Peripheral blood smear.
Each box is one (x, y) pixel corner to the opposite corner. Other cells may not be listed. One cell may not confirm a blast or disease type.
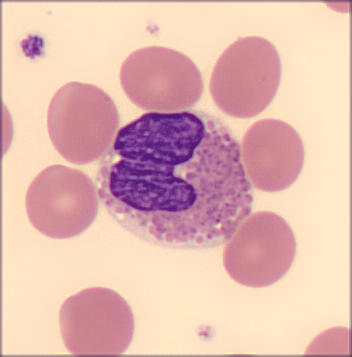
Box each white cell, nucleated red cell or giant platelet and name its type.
Eosinophil: (96, 108) to (252, 253)